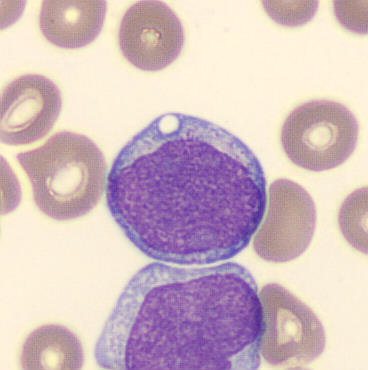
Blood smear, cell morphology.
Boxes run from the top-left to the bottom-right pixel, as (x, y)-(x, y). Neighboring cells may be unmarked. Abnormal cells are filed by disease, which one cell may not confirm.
Monoblast: (61, 268)-(298, 365)
Monoblast: (102, 109)-(272, 273)